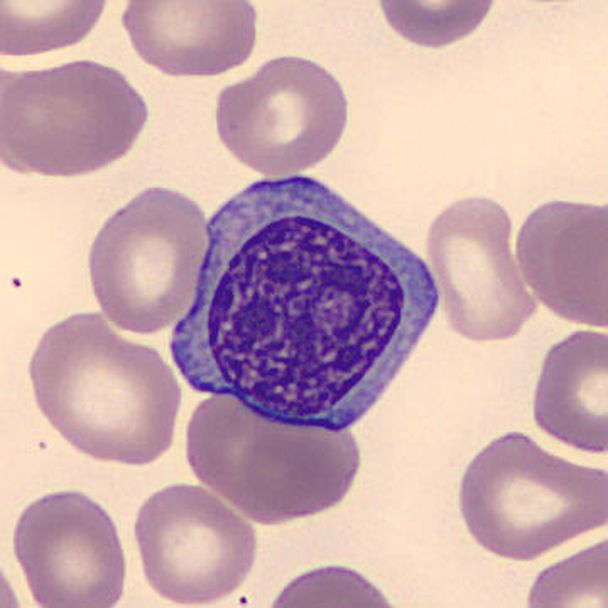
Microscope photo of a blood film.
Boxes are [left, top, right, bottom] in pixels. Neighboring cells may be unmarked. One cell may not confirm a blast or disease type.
[169, 169, 437, 430]: monoblast